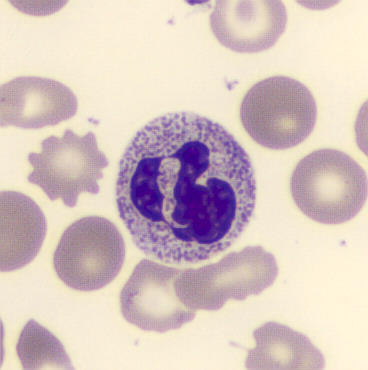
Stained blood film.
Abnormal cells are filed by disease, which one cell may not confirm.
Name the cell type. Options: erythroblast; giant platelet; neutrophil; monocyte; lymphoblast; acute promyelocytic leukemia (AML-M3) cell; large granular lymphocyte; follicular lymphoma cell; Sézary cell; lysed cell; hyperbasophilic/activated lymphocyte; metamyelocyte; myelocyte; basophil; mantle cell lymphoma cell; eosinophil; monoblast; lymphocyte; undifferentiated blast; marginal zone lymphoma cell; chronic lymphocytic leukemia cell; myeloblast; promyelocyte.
Neutrophil.